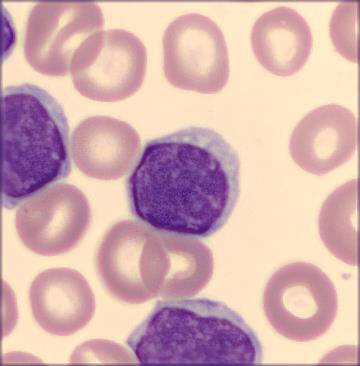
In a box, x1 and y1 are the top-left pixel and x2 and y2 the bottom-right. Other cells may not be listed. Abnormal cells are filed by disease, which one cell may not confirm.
Microscope photo of a blood film.
3 cells are marked: chronic lymphocytic leukemia cell (3).
Chronic lymphocytic leukemia cell: x1=0 y1=57 x2=67 y2=239
Chronic lymphocytic leukemia cell: x1=111 y1=294 x2=237 y2=366
Chronic lymphocytic leukemia cell: x1=126 y1=124 x2=240 y2=238